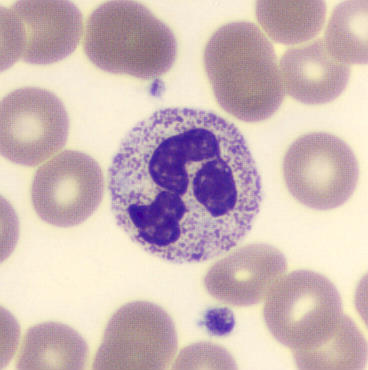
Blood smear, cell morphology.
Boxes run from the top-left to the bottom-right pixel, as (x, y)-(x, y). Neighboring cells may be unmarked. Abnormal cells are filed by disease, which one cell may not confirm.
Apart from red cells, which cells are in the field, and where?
Neutrophil: (106, 106)-(264, 265)